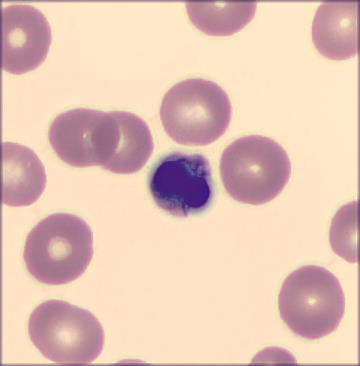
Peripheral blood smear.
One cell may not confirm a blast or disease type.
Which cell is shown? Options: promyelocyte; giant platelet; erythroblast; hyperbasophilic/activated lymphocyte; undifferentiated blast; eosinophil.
The cell is an erythroblast.